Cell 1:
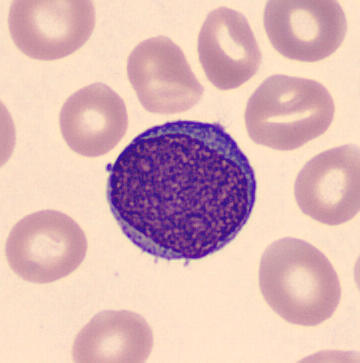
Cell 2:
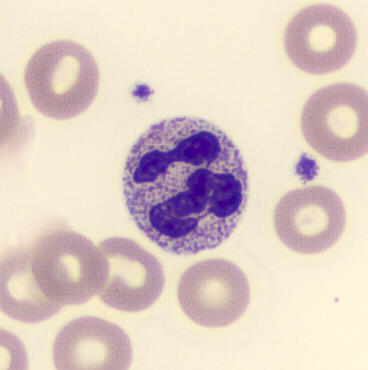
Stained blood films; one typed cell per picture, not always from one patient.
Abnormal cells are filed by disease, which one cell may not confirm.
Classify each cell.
Cell 1: marginal zone lymphoma cell
Cell 2: neutrophil